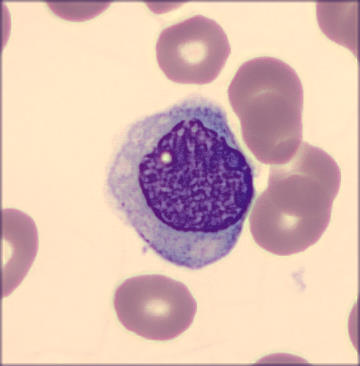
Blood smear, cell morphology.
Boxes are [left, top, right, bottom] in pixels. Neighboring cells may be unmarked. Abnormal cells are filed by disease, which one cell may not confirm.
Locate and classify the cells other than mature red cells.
Monocyte: [102, 97, 255, 272]